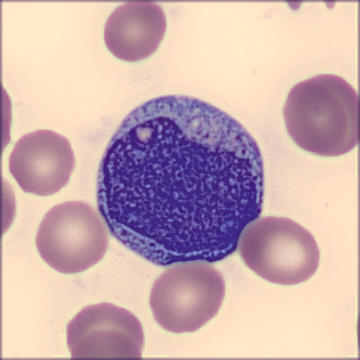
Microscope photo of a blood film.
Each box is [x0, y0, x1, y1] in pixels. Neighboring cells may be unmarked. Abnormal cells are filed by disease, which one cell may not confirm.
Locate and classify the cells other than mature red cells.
Acute promyelocytic leukemia (AML-M3) cell: [93, 94, 267, 268]